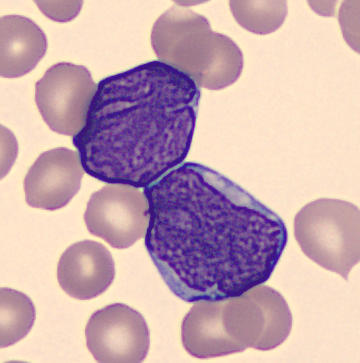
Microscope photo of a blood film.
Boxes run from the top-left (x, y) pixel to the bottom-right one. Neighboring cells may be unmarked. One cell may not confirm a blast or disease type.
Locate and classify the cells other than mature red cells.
Lymphoblast: (71, 60) to (202, 189)
Lymphoblast: (139, 159) to (286, 304)